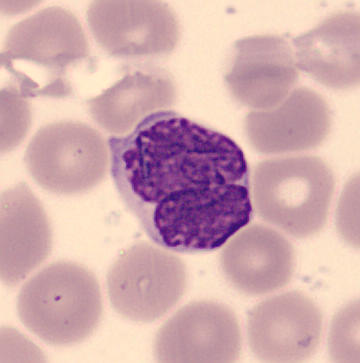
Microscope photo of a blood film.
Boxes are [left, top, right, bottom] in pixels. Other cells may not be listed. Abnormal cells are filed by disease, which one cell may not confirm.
Sézary cell: [108, 109, 253, 254]